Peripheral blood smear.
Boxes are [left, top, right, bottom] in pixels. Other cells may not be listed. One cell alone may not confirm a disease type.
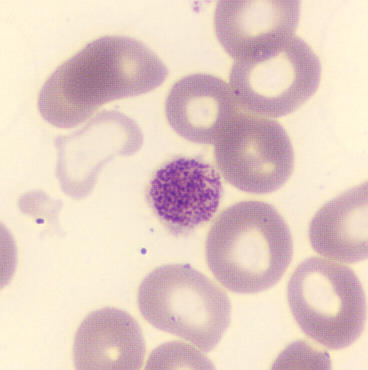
Giant platelet: [145, 157, 223, 234]